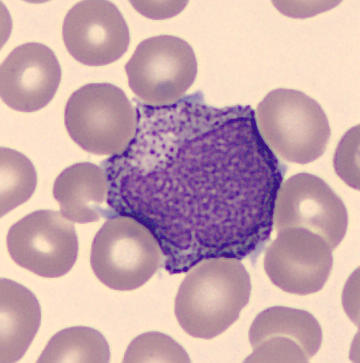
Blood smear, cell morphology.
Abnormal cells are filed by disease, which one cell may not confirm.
This is a promyelocyte.